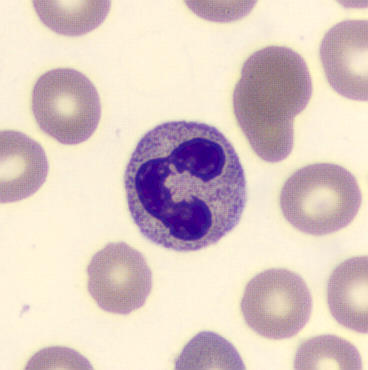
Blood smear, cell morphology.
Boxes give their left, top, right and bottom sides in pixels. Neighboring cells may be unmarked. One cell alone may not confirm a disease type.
left=122, top=117, right=250, bottom=254: neutrophil